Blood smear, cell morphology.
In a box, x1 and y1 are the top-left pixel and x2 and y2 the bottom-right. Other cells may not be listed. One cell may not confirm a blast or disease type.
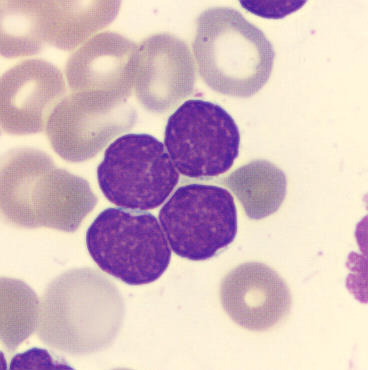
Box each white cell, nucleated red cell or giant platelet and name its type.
4 cells are marked: follicular lymphoma cell (4).
Follicular lymphoma cell: x1=82 y1=118 x2=164 y2=205
Follicular lymphoma cell: x1=84 y1=209 x2=168 y2=284
Follicular lymphoma cell: x1=158 y1=177 x2=240 y2=260
Follicular lymphoma cell: x1=163 y1=99 x2=240 y2=179